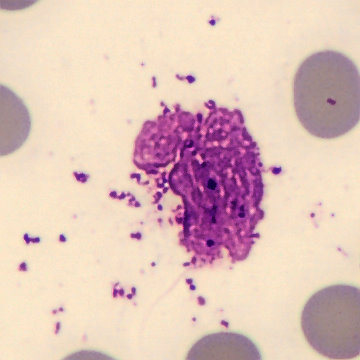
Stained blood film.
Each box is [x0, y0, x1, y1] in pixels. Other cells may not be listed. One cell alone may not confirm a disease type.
Lysed cell: [129, 98, 270, 272]